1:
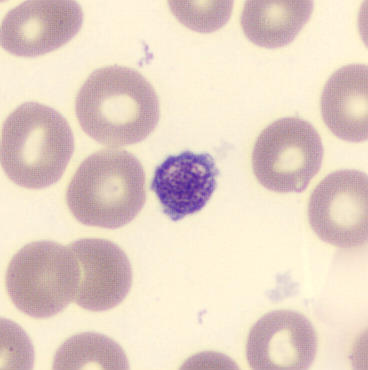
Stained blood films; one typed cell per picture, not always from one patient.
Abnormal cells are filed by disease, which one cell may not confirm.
Giant platelet.
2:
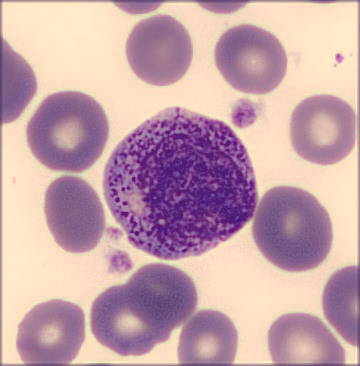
Promyelocyte.
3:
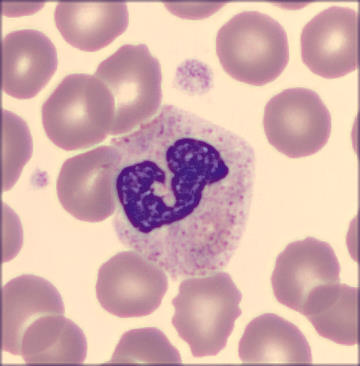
Neutrophil.